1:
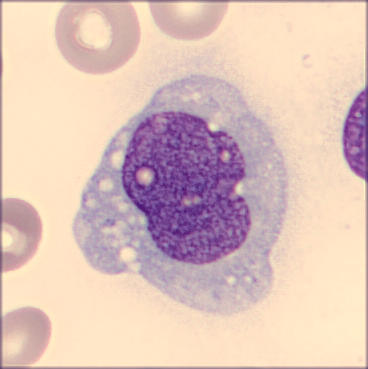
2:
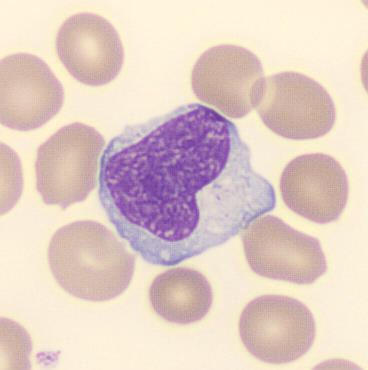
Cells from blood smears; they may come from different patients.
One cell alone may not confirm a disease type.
1: monoblast
2: hyperbasophilic/activated lymphocyte